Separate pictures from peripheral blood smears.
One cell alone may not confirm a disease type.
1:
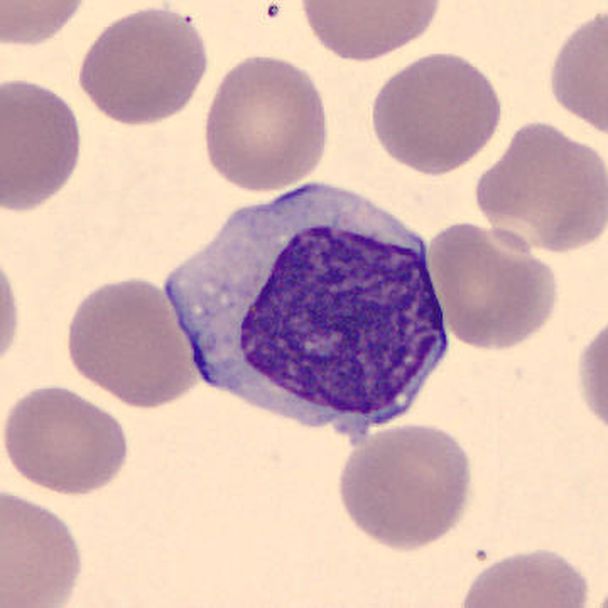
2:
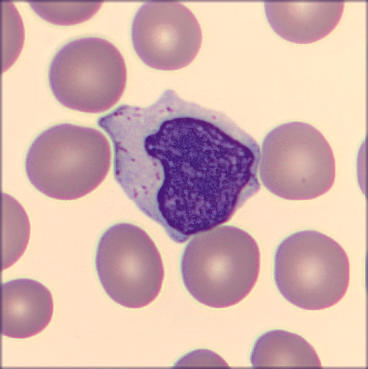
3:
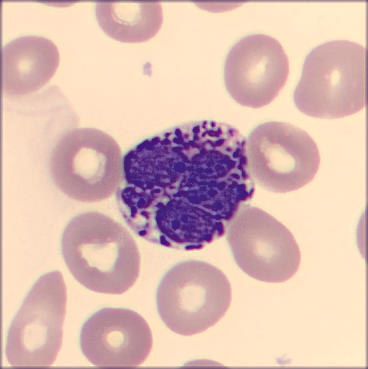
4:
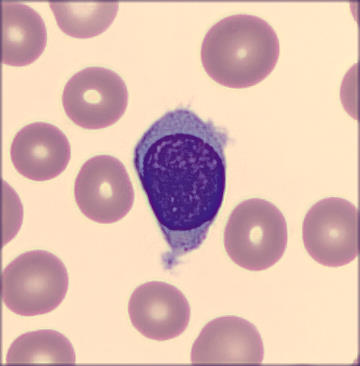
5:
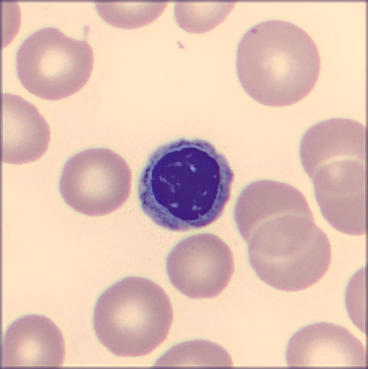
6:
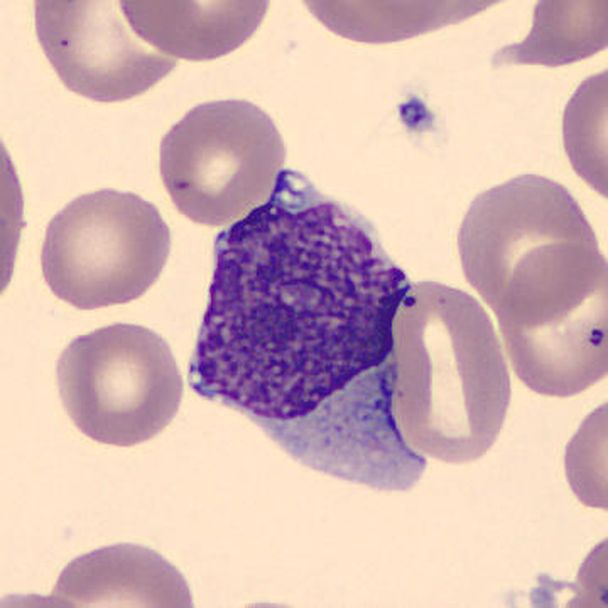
1: hyperbasophilic/activated lymphocyte
2: large granular lymphocyte
3: basophil
4: lymphocyte
5: erythroblast
6: myeloblast